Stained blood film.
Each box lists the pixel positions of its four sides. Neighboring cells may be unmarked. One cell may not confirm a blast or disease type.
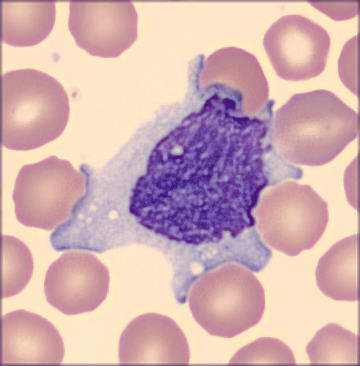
Marginal zone lymphoma cell: left=58, top=90, right=281, bottom=298